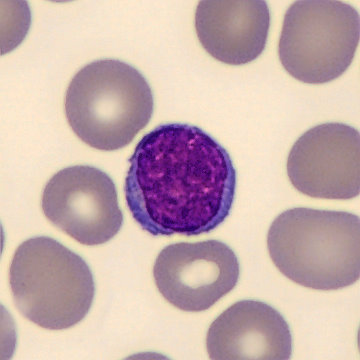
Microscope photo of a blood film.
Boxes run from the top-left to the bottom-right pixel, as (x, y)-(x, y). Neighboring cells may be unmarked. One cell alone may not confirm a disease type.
Lymphocyte: (123, 121)-(240, 239)